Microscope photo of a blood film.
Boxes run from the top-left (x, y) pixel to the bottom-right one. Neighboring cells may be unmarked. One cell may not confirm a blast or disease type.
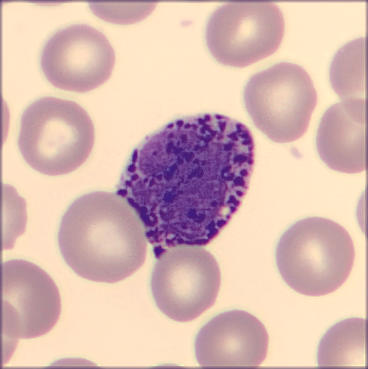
Basophil: (116, 108) to (256, 248)